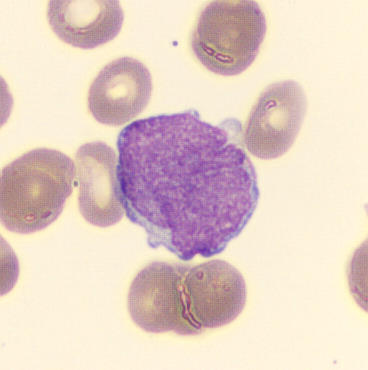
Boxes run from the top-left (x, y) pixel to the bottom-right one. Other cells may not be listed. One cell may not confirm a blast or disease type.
Stained blood film.
Acute promyelocytic leukemia (AML-M3) cell: (111, 108) to (262, 261)